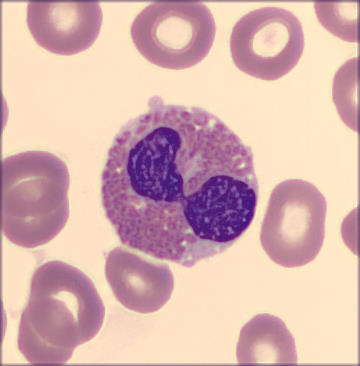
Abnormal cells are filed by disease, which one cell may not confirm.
Microscope photo of a blood film.
Classified as an eosinophil.